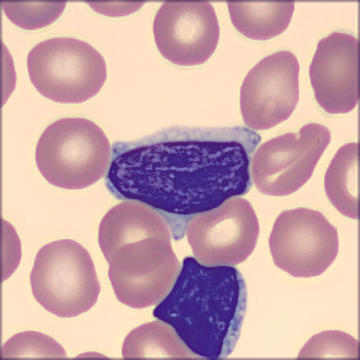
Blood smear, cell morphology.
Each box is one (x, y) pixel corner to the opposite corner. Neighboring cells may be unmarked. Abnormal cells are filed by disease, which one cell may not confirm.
(104, 120) to (261, 239): chronic lymphocytic leukemia cell
(154, 255) to (249, 358): chronic lymphocytic leukemia cell